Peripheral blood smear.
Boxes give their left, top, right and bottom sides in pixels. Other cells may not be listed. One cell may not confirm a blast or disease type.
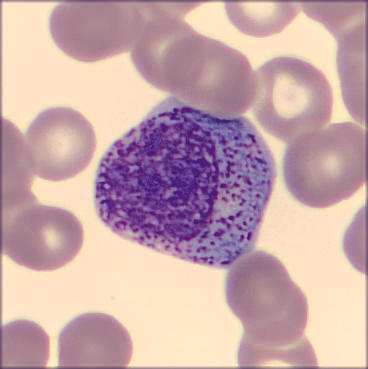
left=92, top=95, right=275, bottom=269: promyelocyte